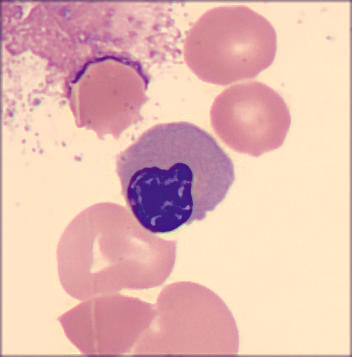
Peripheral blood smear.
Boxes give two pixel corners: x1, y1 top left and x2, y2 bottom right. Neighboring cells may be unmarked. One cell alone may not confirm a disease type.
Erythroblast: x1=116 y1=120 x2=235 y2=234